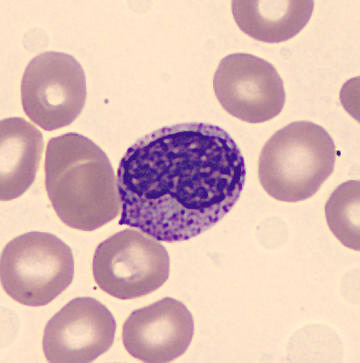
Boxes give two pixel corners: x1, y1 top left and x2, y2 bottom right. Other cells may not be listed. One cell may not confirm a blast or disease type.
Stained blood film.
x1=114 y1=120 x2=248 y2=244: metamyelocyte